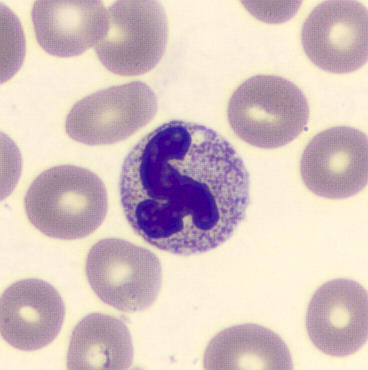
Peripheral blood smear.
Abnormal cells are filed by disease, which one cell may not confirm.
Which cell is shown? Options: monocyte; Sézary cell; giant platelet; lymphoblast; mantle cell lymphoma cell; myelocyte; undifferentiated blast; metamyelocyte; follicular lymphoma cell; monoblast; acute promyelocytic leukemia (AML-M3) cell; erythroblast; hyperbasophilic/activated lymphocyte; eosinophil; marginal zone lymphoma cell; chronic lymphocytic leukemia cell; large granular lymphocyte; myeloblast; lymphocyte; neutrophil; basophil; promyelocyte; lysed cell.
Neutrophil.